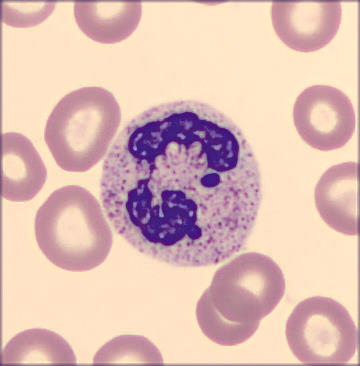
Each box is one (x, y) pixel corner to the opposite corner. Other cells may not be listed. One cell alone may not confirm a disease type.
Blood smear, cell morphology.
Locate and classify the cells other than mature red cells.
Neutrophil: (98, 98) to (263, 270)